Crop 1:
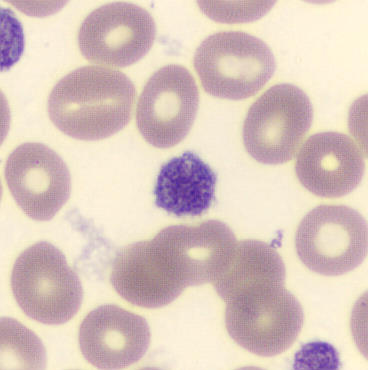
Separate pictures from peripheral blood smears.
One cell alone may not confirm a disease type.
Giant platelet.
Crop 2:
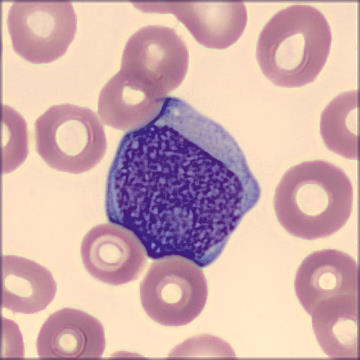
Undifferentiated blast.